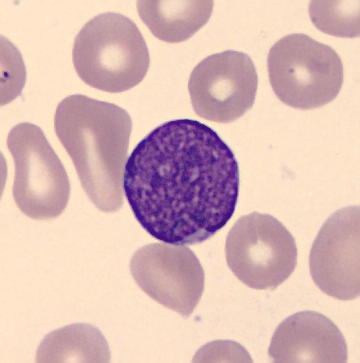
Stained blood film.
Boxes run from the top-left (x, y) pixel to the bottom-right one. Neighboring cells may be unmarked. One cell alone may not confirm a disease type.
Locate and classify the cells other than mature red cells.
Lymphoblast: (121, 117) to (242, 246)